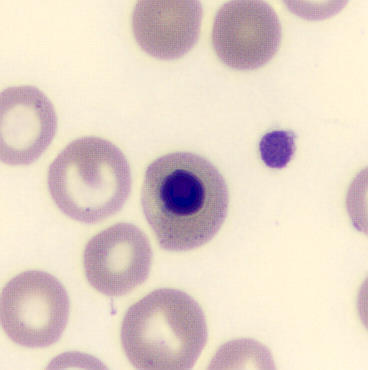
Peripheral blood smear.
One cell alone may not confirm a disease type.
Erythroblast.